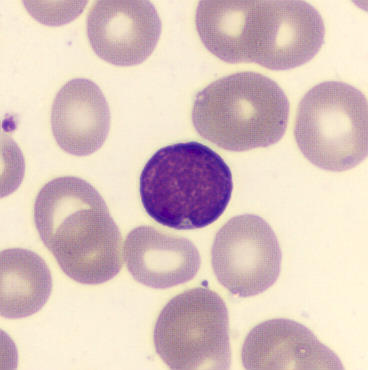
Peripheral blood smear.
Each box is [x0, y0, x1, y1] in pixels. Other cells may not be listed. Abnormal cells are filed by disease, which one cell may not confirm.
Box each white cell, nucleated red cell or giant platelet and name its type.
Mantle cell lymphoma cell: [138, 138, 233, 229]